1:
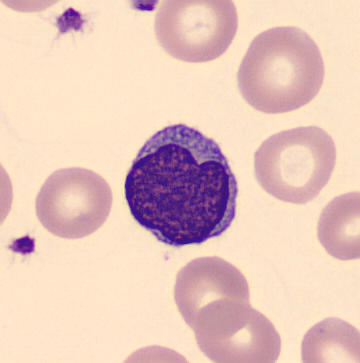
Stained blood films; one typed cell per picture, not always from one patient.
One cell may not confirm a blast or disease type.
Marginal zone lymphoma cell.
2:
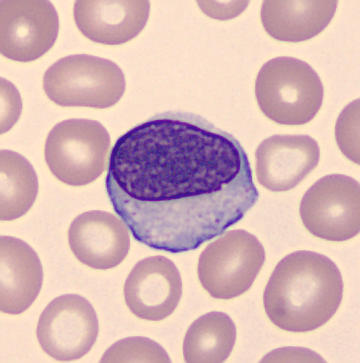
Hyperbasophilic/activated lymphocyte.
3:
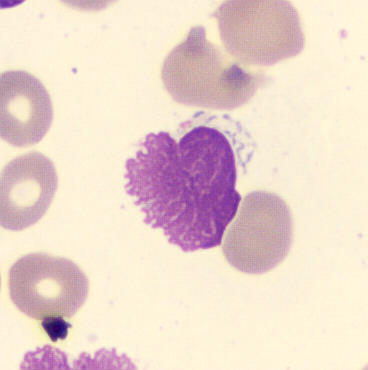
Lysed cell.